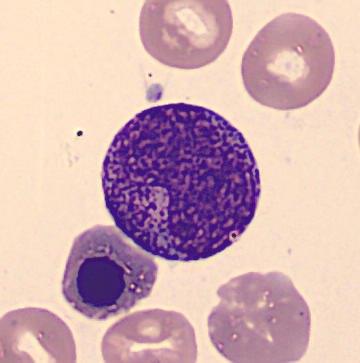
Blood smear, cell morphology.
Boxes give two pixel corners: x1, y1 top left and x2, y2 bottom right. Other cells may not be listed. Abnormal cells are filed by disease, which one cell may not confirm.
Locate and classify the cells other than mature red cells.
Erythroblast: x1=56 y1=212 x2=160 y2=328
Promyelocyte: x1=98 y1=101 x2=263 y2=263